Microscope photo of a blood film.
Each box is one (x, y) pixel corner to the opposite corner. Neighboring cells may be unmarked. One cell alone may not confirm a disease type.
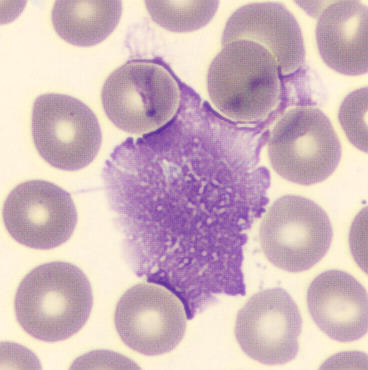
Lysed cell: (100, 82) to (271, 319)